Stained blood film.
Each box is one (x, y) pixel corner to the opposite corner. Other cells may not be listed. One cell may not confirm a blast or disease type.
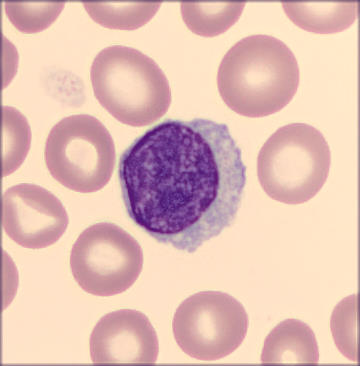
Chronic lymphocytic leukemia cell: (117, 116) to (246, 252)